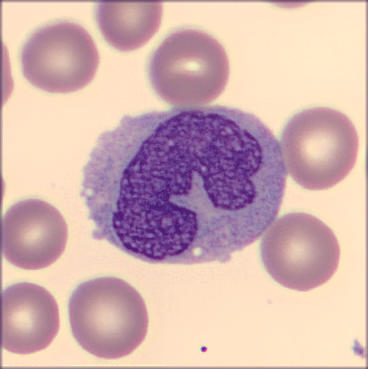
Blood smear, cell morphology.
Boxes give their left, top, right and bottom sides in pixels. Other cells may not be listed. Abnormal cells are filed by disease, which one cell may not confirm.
Monocyte: left=80, top=104, right=284, bottom=267